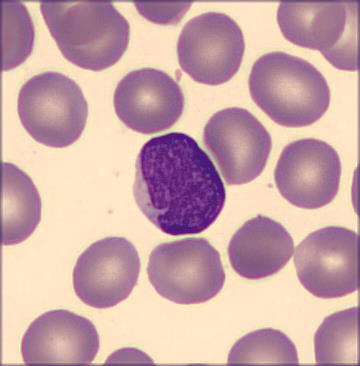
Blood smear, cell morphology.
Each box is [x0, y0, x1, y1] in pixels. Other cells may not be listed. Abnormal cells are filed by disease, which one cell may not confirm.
Follicular lymphoma cell: [130, 131, 225, 236]